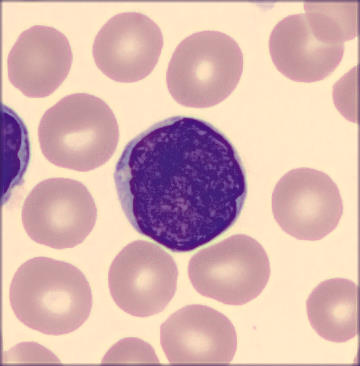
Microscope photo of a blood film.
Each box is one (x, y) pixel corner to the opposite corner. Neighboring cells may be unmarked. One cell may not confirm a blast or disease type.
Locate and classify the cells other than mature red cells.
Sézary cell: (113, 115) to (248, 254)